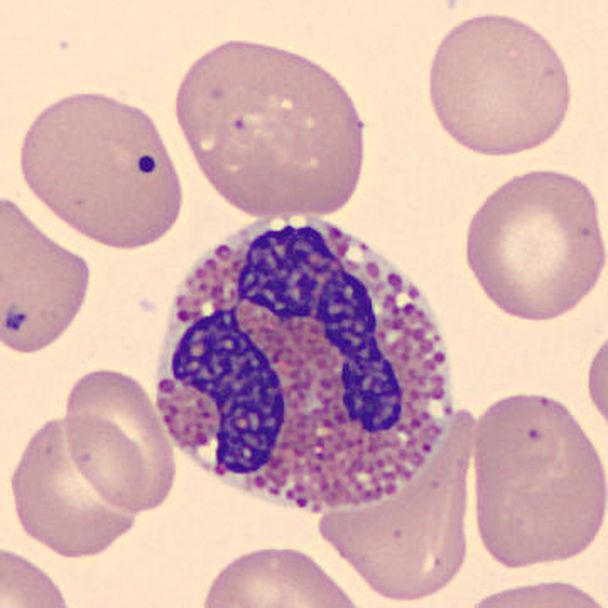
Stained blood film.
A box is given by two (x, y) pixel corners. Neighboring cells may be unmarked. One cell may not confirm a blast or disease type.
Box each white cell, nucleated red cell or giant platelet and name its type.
Eosinophil: (153, 213)-(449, 513)